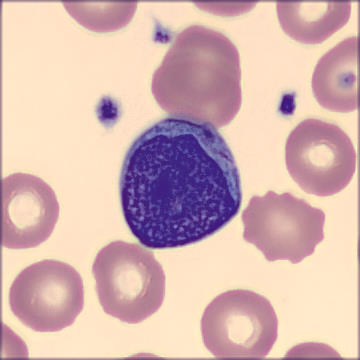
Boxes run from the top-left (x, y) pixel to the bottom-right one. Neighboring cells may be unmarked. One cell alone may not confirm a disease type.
Microscope photo of a blood film.
Myeloblast: (117, 114) to (244, 251)